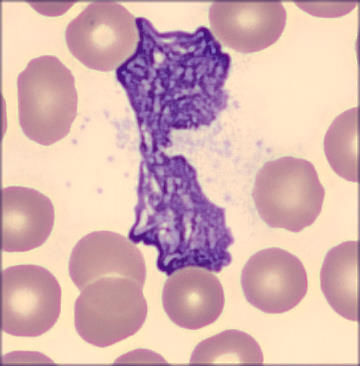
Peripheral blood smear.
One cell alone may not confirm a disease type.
This is a lysed cell.